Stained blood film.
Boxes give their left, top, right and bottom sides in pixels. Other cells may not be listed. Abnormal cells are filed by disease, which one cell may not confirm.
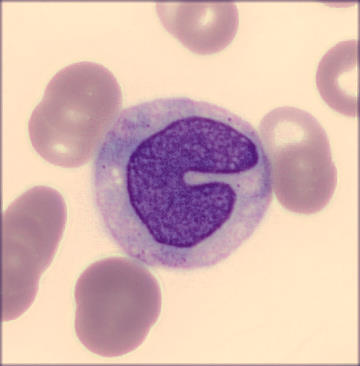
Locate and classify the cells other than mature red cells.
Monocyte: left=89, top=94, right=273, bottom=273